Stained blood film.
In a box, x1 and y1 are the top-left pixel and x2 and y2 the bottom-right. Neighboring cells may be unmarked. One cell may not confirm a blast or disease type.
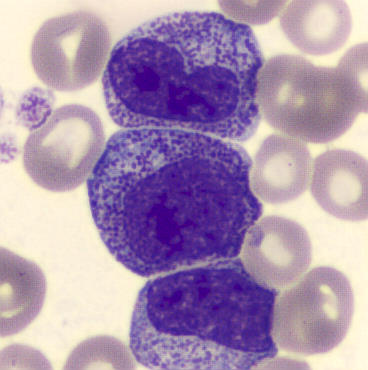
Promyelocyte: x1=86 y1=122 x2=263 y2=278
Metamyelocyte: x1=101 y1=6 x2=267 y2=148
Myelocyte: x1=126 y1=255 x2=281 y2=369
3 cells are marked: promyelocyte (1), metamyelocyte (1) and myelocyte (1).